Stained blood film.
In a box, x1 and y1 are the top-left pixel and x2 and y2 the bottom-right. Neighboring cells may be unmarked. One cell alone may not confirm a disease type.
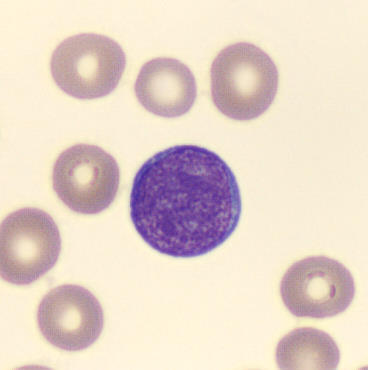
Undifferentiated blast: x1=127 y1=140 x2=245 y2=259